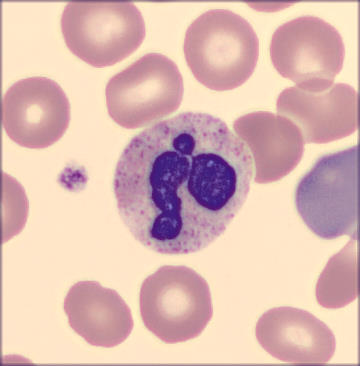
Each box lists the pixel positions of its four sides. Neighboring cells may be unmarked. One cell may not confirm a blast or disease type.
Stained blood film.
Neutrophil: left=111, top=109, right=253, bottom=259